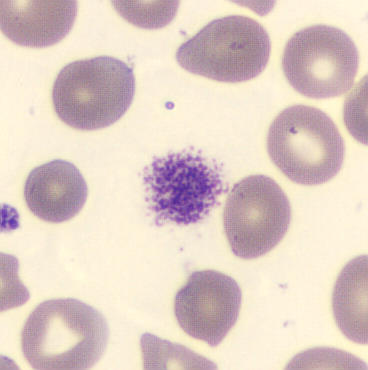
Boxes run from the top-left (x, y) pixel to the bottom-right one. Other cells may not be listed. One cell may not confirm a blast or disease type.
Peripheral blood smear.
Giant platelet: (136, 143) to (226, 230)